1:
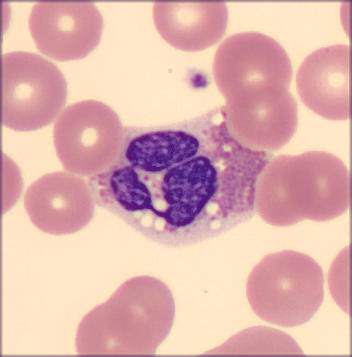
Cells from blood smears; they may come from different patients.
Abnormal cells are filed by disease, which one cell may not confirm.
Eosinophil.
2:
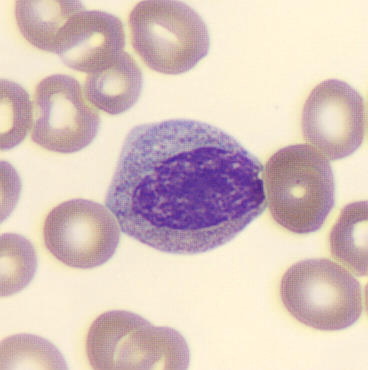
Myelocyte.